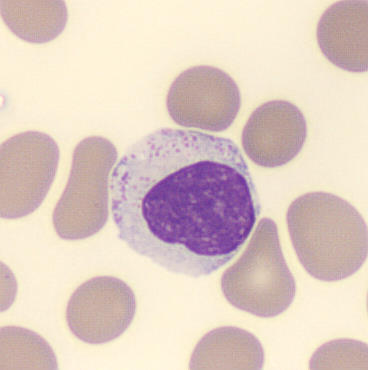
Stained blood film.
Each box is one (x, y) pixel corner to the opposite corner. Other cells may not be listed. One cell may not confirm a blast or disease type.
Large granular lymphocyte: (106, 122) to (259, 280)